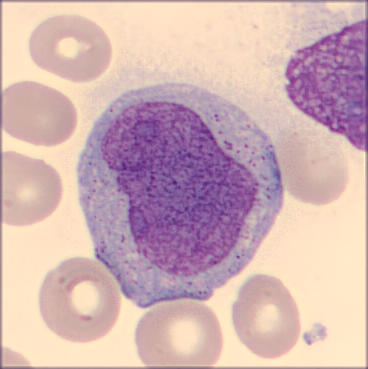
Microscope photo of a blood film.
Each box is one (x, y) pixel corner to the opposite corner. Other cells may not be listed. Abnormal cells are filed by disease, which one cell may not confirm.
(77, 81) to (281, 306): monoblast